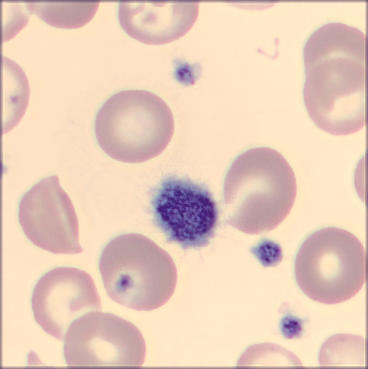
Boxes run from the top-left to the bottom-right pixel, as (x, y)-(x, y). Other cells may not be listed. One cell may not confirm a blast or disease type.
Peripheral blood smear.
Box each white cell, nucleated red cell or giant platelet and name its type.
Giant platelet: (148, 173)-(218, 247)